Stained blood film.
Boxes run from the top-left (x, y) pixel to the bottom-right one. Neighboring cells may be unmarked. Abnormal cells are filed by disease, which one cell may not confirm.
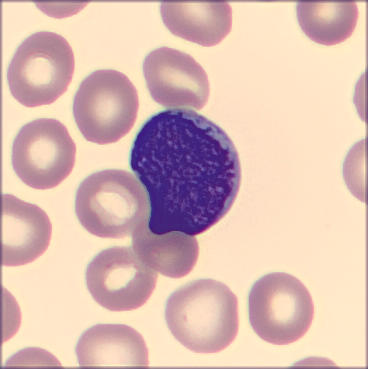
Lymphoblast: (128, 105) to (242, 274)